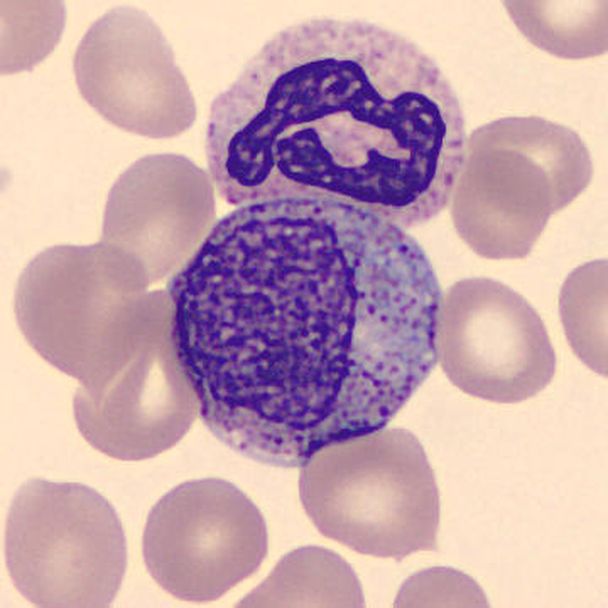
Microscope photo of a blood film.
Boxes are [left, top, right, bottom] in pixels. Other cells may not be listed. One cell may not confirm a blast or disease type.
Myelocyte: [167, 194, 441, 470]
Neutrophil: [205, 11, 464, 244]